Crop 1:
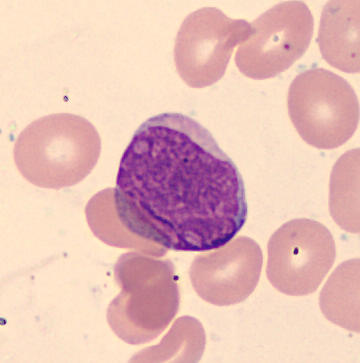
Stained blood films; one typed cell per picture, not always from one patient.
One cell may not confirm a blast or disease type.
Lymphoblast.
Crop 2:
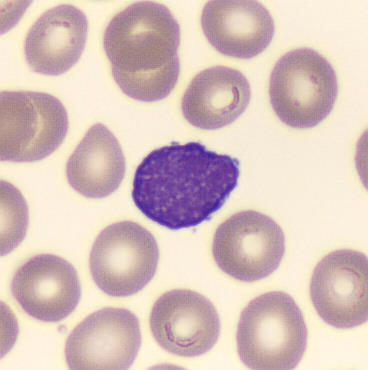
Lymphoblast.